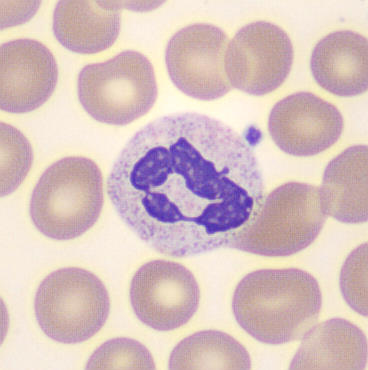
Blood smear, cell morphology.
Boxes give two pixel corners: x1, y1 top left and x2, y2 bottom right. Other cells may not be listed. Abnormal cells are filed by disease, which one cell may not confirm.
Neutrophil: x1=105 y1=107 x2=264 y2=258